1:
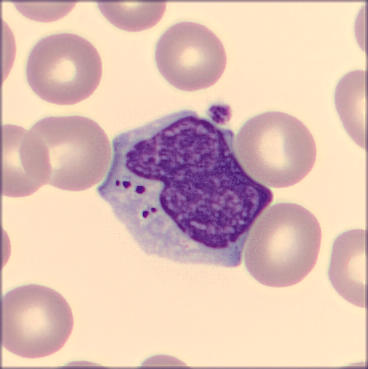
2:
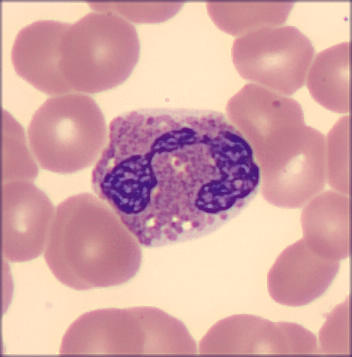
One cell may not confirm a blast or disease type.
Separate pictures from peripheral blood smears.
1: large granular lymphocyte
2: eosinophil